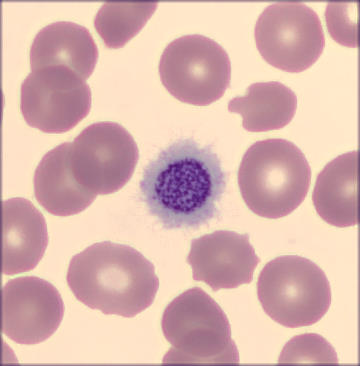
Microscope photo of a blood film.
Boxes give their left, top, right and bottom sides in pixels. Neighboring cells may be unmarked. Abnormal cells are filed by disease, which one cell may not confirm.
left=138, top=139, right=225, bottom=230: giant platelet